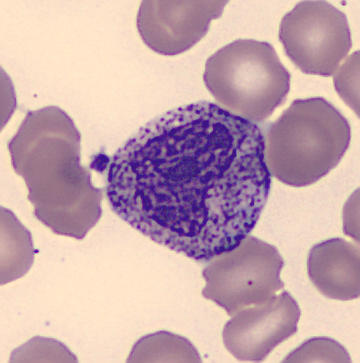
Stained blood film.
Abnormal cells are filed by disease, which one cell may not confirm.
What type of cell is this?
The cell is a metamyelocyte.